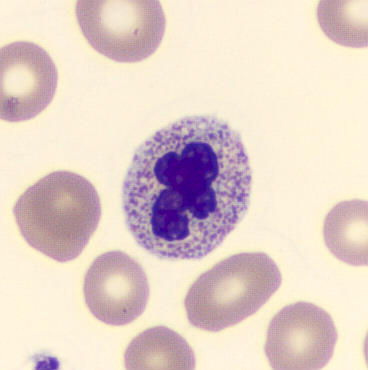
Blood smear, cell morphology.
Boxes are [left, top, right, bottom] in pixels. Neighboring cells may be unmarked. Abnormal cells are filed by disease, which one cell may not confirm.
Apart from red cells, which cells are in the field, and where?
Neutrophil: [119, 114, 256, 264]